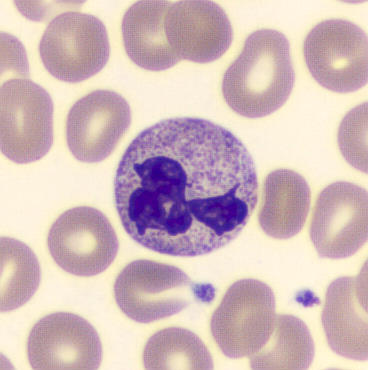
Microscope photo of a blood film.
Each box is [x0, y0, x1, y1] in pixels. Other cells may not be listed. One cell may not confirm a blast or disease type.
[111, 114, 262, 261]: neutrophil